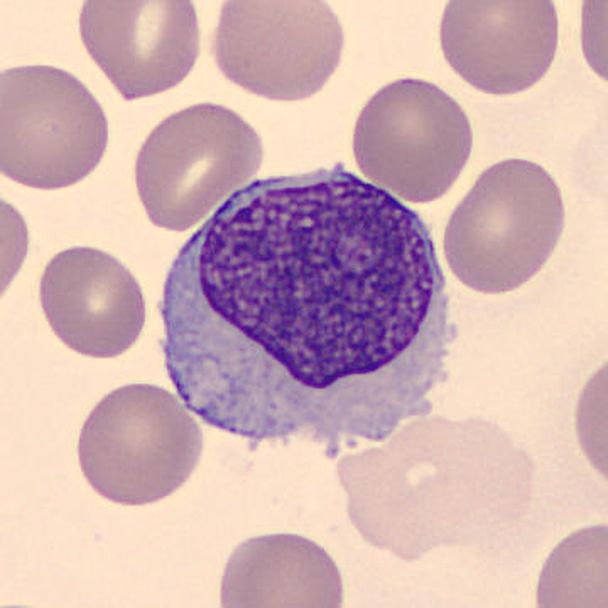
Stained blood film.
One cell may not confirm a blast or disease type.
Classified as a marginal zone lymphoma cell.